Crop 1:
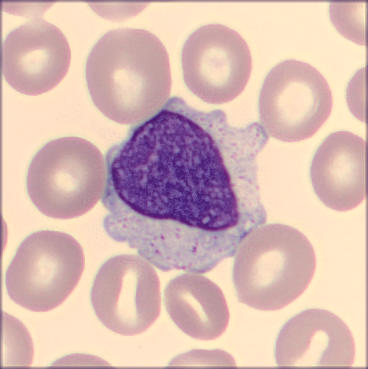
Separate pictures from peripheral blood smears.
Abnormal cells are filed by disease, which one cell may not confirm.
Large granular lymphocyte.
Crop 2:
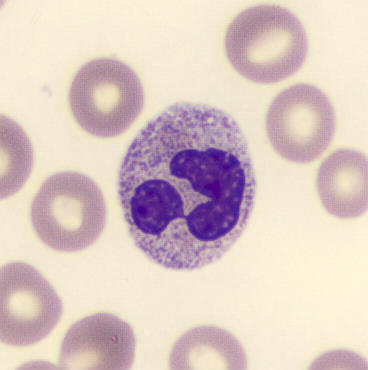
Neutrophil.
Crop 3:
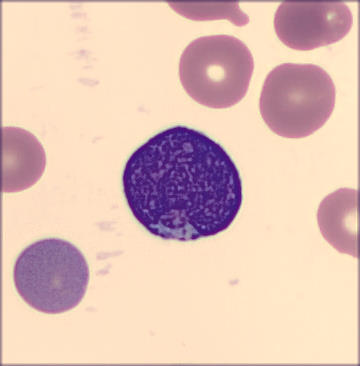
Lymphoblast.
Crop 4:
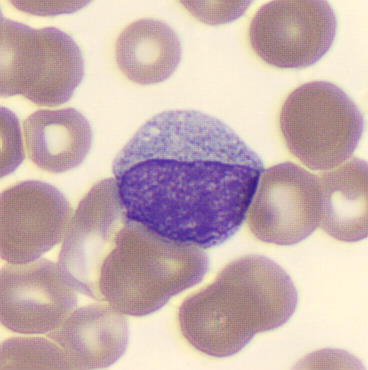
Myelocyte.